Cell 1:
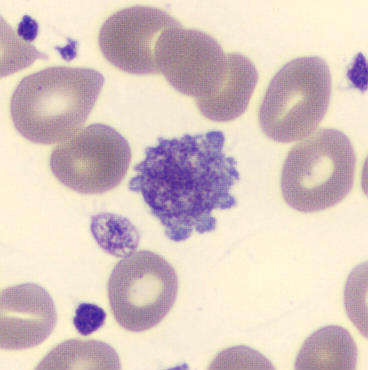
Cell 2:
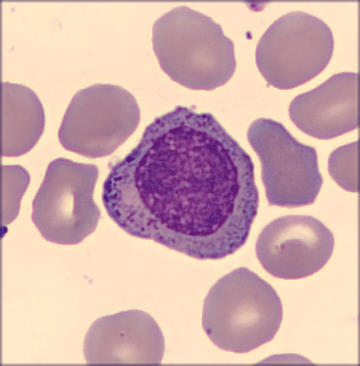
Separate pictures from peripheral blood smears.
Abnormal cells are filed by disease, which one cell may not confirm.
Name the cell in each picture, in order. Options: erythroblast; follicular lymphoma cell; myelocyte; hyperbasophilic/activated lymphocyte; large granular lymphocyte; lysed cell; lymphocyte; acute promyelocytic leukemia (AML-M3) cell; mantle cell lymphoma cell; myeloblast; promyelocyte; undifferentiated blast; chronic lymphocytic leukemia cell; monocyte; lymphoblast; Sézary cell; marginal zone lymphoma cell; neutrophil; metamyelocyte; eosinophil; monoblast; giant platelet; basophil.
Cell 1: giant platelet
Cell 2: metamyelocyte